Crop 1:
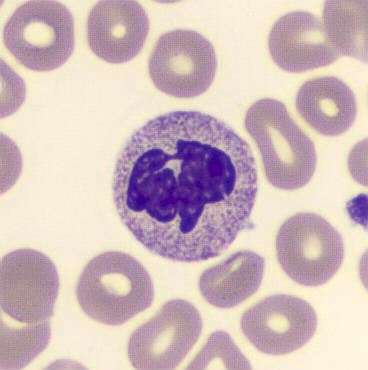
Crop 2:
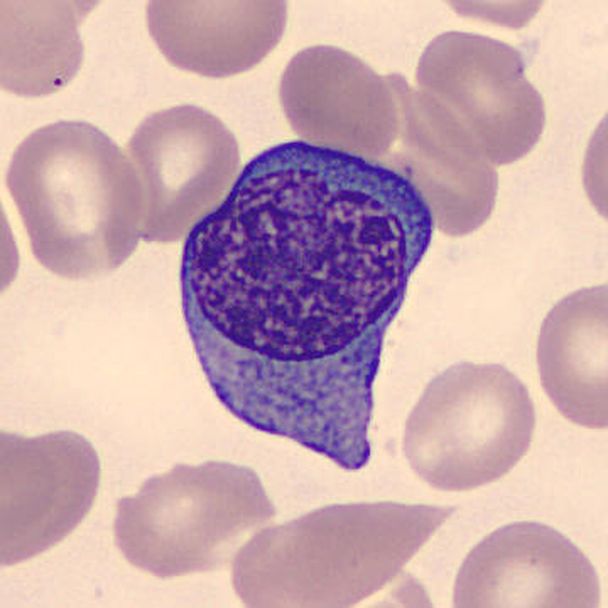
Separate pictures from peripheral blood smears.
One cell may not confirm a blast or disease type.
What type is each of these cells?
Crop 1: neutrophil
Crop 2: monoblast